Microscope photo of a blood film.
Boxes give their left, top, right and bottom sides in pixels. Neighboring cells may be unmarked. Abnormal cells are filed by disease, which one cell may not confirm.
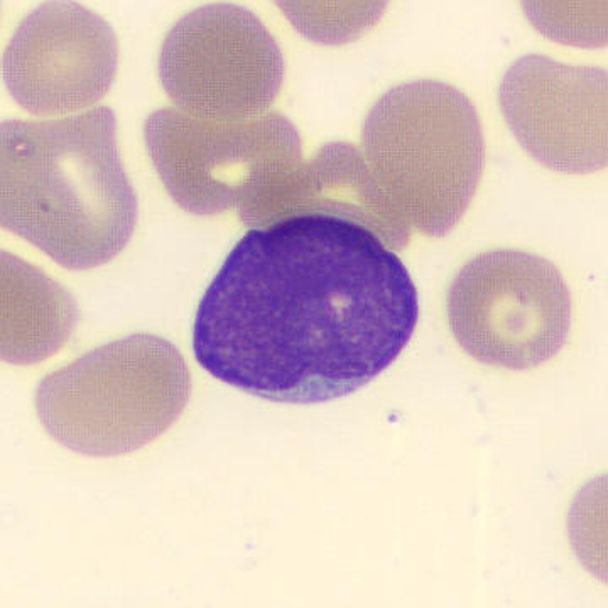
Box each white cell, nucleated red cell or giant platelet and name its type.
Undifferentiated blast: left=189, top=207, right=425, bottom=410